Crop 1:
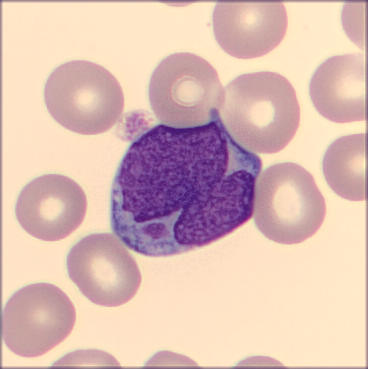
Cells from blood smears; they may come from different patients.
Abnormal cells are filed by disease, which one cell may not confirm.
Myeloblast.
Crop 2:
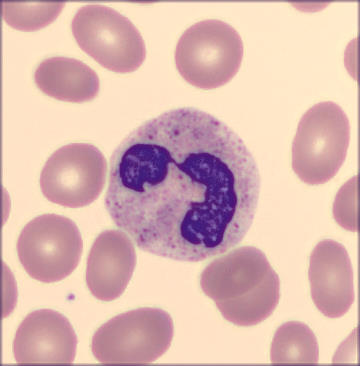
Neutrophil.
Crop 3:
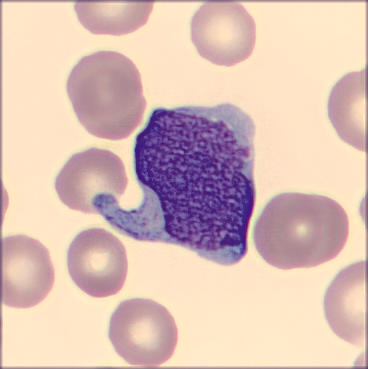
Myeloblast.
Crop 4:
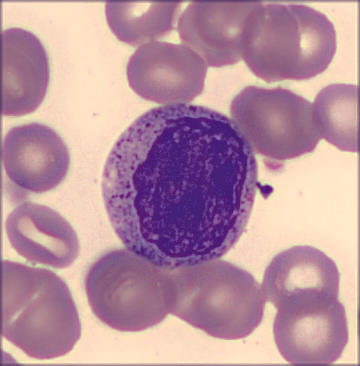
Myelocyte.